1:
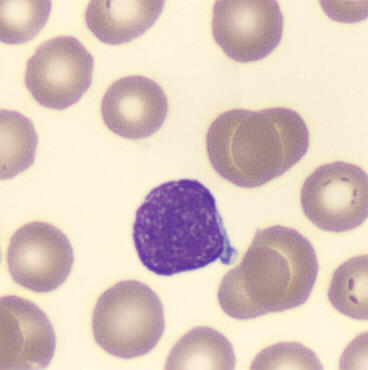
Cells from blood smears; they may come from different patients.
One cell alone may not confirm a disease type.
Lymphoblast.
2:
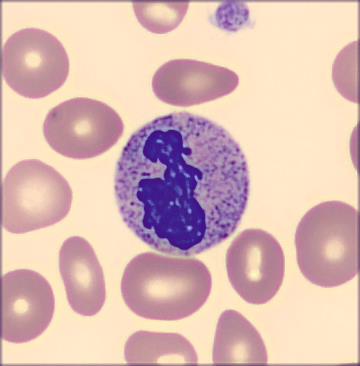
Neutrophil.
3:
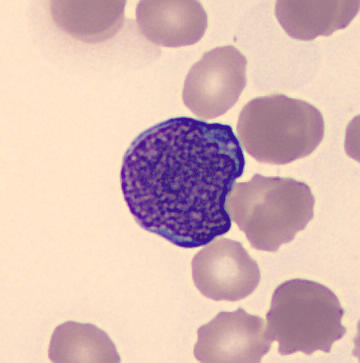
Myeloblast.